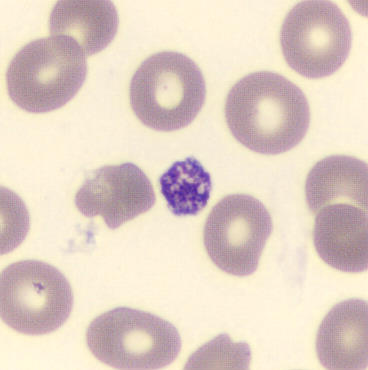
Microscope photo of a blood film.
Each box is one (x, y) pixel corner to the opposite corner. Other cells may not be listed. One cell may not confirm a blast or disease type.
Giant platelet: (158, 155) to (214, 218)